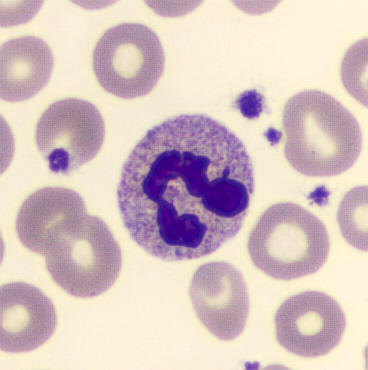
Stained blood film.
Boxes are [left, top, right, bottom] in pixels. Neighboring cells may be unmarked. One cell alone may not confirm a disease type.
[114, 111, 257, 265]: neutrophil